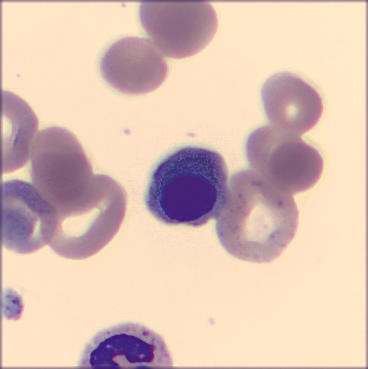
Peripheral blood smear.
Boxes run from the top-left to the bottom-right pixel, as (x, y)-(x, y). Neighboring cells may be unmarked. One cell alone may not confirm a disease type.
(142, 144)-(230, 227): erythroblast